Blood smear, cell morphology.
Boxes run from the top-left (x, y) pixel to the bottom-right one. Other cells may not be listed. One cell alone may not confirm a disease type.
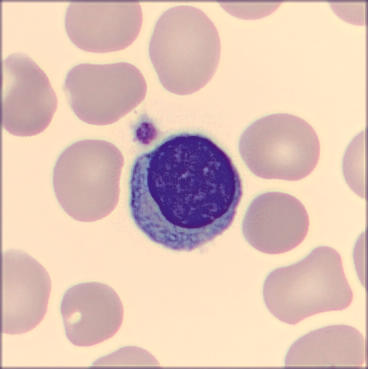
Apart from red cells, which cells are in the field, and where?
Lymphocyte: (127, 130) to (241, 252)